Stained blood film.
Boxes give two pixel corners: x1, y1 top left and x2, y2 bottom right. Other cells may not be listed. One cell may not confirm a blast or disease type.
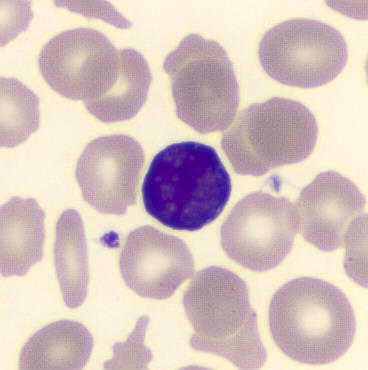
x1=141 y1=137 x2=232 y2=233: chronic lymphocytic leukemia cell